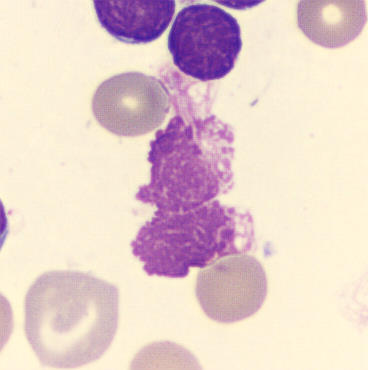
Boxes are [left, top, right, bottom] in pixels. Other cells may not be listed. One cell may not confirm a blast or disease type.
Peripheral blood smear.
[128, 89, 254, 285]: lysed cell